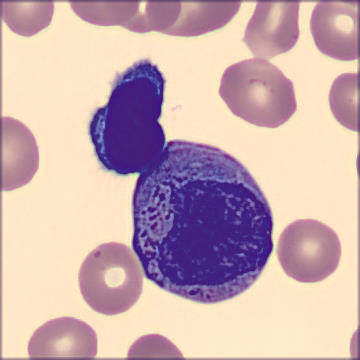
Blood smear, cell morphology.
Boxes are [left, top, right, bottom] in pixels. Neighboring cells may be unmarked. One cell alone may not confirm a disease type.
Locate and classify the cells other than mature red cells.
Lymphocyte: [84, 69, 162, 168]
Acute promyelocytic leukemia (AML-M3) cell: [129, 139, 275, 305]